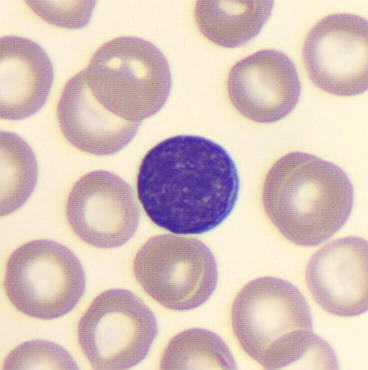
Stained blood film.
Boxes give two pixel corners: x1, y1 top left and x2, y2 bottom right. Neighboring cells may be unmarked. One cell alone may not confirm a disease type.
Lymphoblast: x1=133 y1=131 x2=244 y2=237